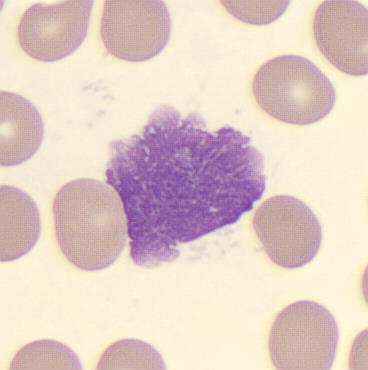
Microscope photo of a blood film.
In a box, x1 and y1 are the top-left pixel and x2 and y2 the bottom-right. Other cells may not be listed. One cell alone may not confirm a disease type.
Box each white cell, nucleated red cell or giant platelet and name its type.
Lysed cell: x1=105 y1=106 x2=267 y2=268